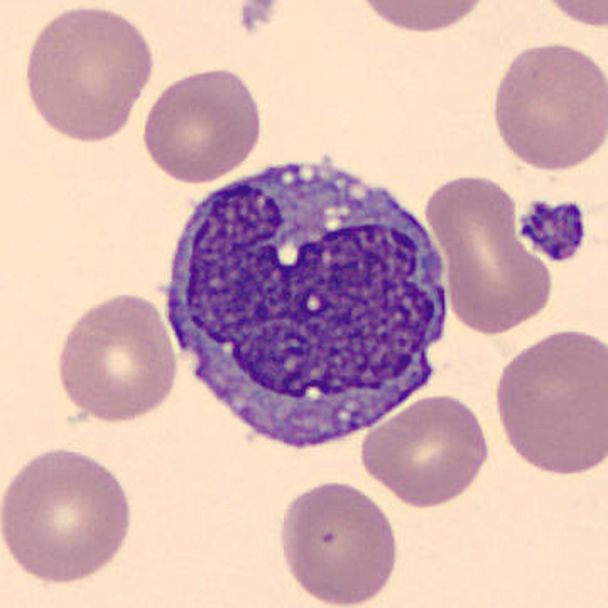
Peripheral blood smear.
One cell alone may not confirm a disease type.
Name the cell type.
This is a monocyte.